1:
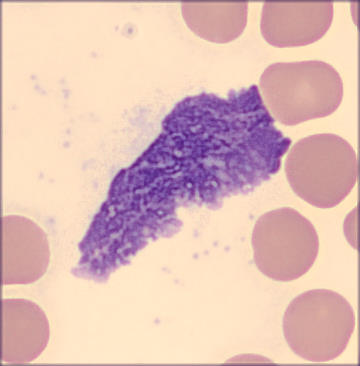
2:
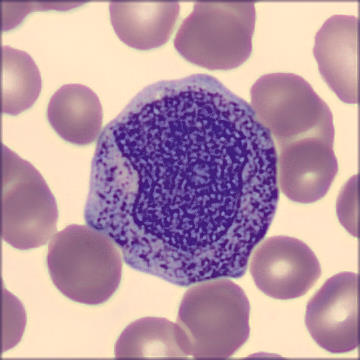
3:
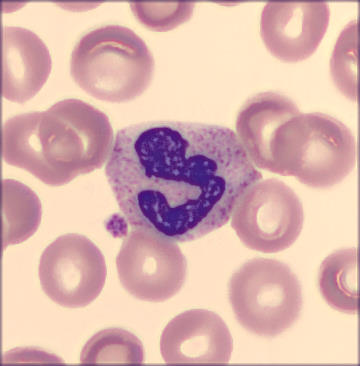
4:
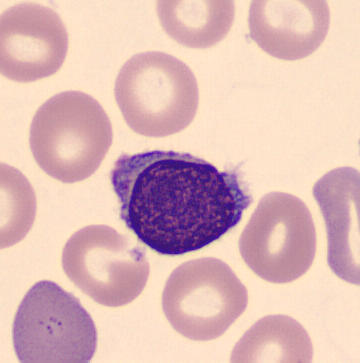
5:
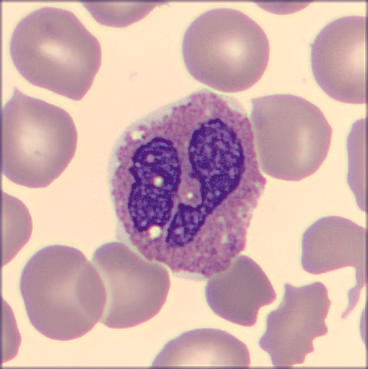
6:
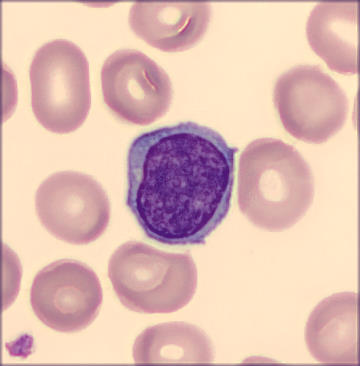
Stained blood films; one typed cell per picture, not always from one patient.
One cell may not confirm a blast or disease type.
1: lysed cell
2: acute promyelocytic leukemia (AML-M3) cell
3: neutrophil
4: marginal zone lymphoma cell
5: eosinophil
6: lymphocyte